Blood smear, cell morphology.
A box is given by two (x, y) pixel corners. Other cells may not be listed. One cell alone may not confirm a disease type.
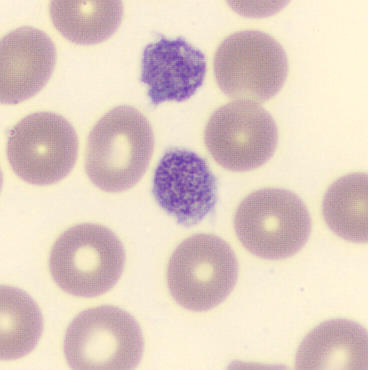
Giant platelet: (137, 34)-(207, 105)